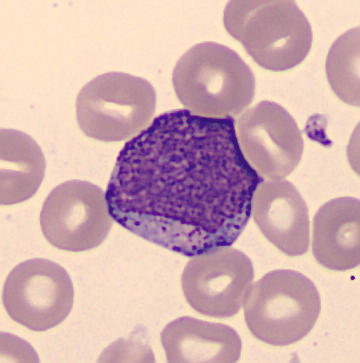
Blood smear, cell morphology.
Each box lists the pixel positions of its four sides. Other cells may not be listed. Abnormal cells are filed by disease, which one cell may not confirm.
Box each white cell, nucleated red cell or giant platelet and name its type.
Large granular lymphocyte: left=103, top=107, right=260, bottom=257